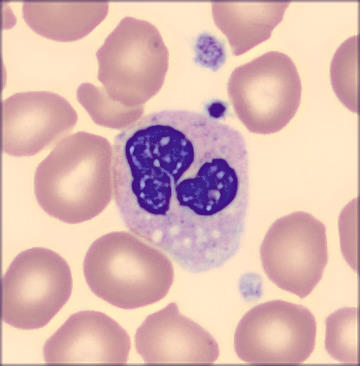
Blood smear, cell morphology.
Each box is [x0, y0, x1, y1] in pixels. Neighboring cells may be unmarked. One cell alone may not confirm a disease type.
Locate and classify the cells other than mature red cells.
Neutrophil: [109, 106, 253, 275]